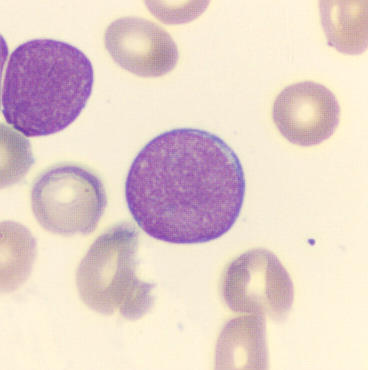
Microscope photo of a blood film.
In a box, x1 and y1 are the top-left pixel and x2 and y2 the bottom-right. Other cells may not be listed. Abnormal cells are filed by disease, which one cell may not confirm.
Lymphoblast: x1=1 y1=35 x2=96 y2=137
Lymphoblast: x1=123 y1=124 x2=248 y2=247